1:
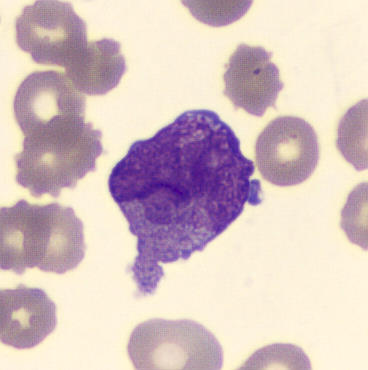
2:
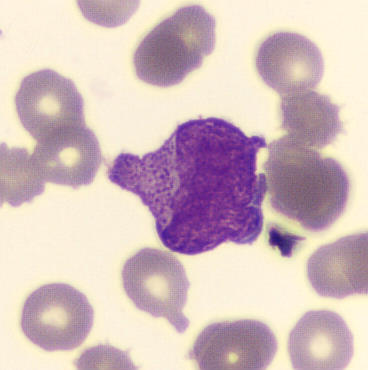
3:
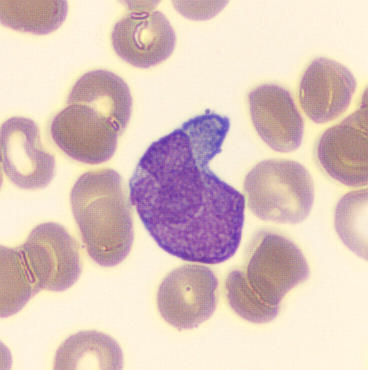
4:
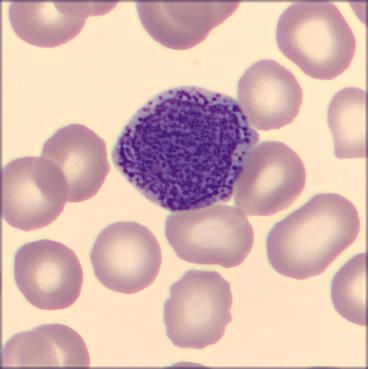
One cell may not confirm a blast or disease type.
Separate pictures from peripheral blood smears.
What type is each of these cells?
1: acute promyelocytic leukemia (AML-M3) cell
2: acute promyelocytic leukemia (AML-M3) cell
3: acute promyelocytic leukemia (AML-M3) cell
4: basophil